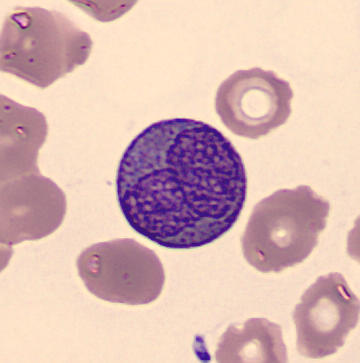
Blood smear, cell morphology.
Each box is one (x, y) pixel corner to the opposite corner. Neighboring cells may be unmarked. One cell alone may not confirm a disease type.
(113, 115) to (249, 252): monoblast